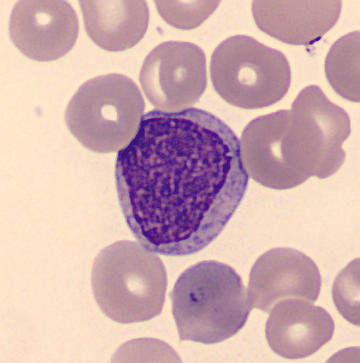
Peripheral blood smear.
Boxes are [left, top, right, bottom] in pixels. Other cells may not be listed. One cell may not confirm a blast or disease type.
Myelocyte: [112, 104, 249, 256]